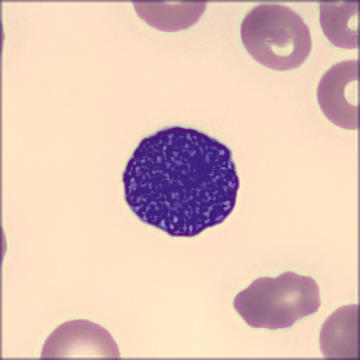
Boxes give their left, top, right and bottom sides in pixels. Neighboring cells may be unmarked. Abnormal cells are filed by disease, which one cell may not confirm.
Microscope photo of a blood film.
Undifferentiated blast: left=121, top=123, right=241, bottom=238